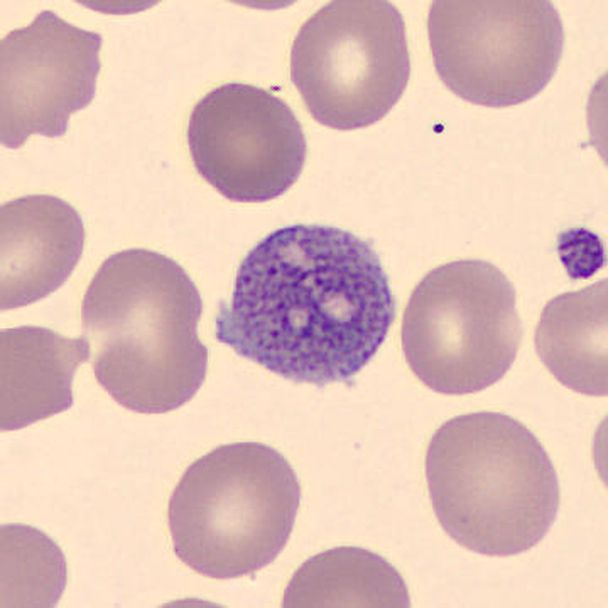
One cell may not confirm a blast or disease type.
Stained blood film.
Cell type: giant platelet.